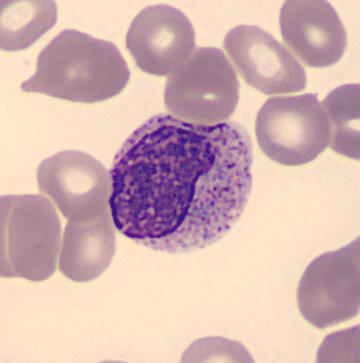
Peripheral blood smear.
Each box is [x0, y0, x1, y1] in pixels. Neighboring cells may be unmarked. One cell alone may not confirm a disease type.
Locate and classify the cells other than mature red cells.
Myelocyte: [106, 112, 254, 256]